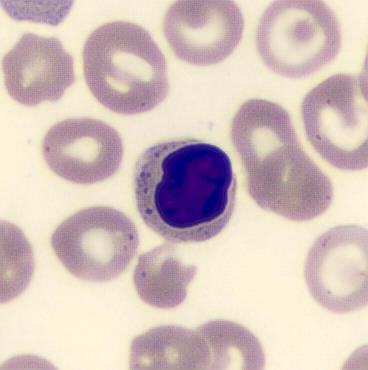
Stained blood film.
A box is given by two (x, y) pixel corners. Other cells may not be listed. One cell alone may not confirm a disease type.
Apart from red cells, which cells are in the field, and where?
Erythroblast: (132, 135)-(238, 243)